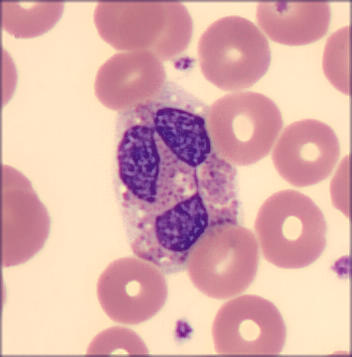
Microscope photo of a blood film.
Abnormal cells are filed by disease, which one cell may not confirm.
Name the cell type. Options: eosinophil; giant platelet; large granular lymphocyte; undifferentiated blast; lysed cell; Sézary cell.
Eosinophil.